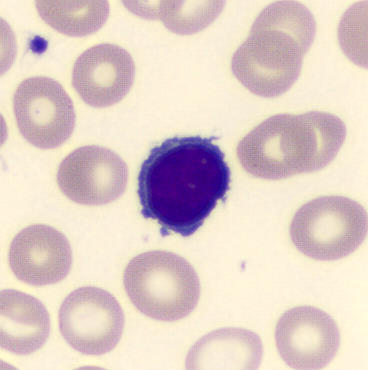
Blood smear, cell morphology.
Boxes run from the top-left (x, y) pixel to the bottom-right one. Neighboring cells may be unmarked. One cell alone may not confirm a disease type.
Lymphocyte: (133, 130) to (232, 239)